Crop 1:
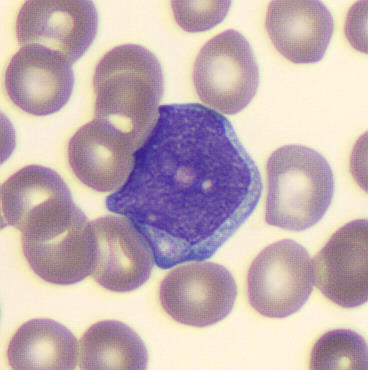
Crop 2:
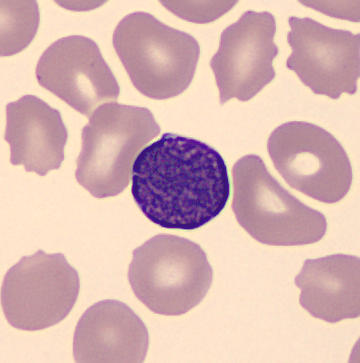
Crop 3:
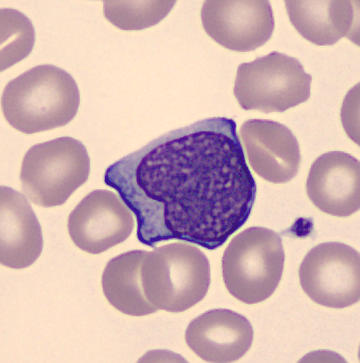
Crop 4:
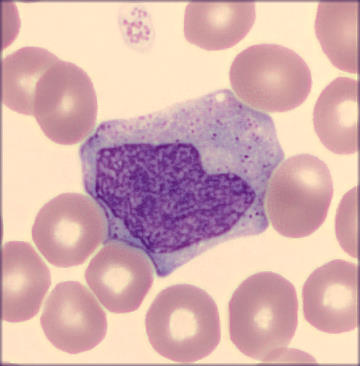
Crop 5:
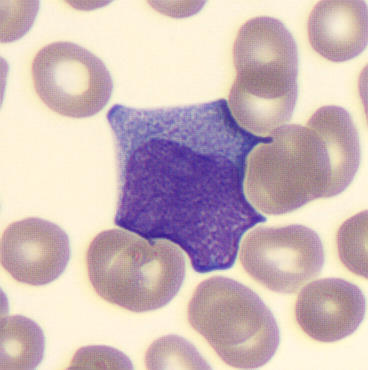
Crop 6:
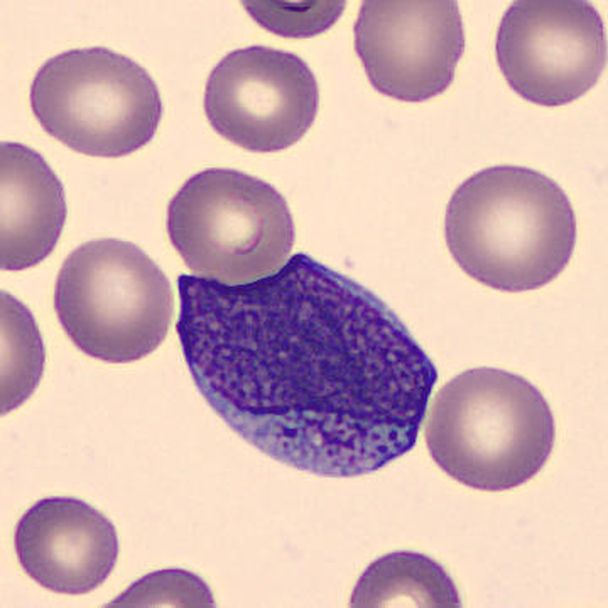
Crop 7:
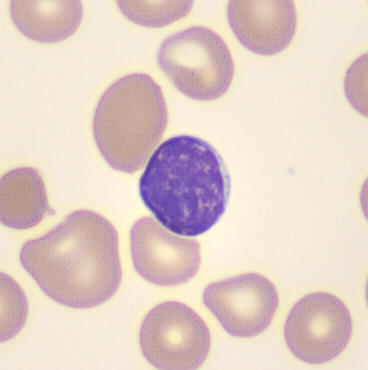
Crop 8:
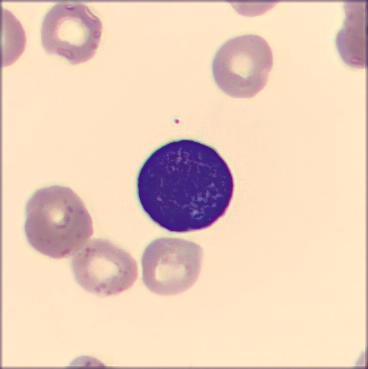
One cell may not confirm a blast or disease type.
Cells from blood smears; they may come from different patients.
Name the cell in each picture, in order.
Crop 1: myeloblast
Crop 2: follicular lymphoma cell
Crop 3: hyperbasophilic/activated lymphocyte
Crop 4: monocyte
Crop 5: myeloblast
Crop 6: myeloblast
Crop 7: lymphocyte
Crop 8: lymphoblast